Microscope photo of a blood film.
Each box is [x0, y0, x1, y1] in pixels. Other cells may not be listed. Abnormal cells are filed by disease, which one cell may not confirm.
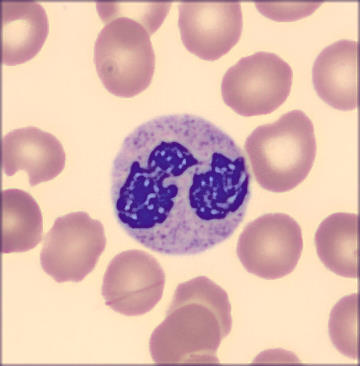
Neutrophil: [108, 112, 252, 259]